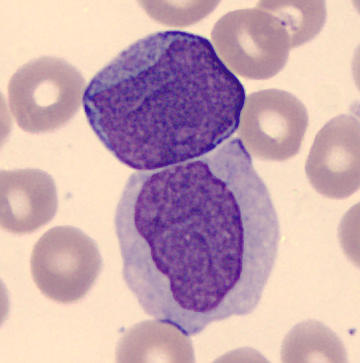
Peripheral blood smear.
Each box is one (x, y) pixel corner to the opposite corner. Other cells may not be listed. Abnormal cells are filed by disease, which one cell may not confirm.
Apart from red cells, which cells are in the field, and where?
Myeloblast: (82, 28) to (245, 174)
Monocyte: (109, 134) to (341, 342)